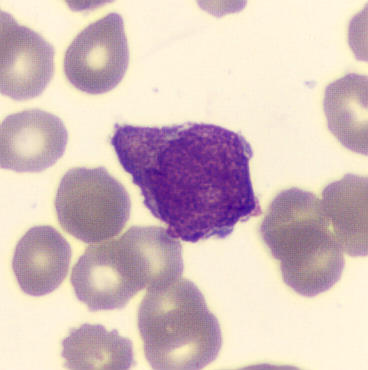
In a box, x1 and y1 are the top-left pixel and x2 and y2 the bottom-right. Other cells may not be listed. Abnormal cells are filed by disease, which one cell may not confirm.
Blood smear, cell morphology.
Acute promyelocytic leukemia (AML-M3) cell: x1=110 y1=117 x2=261 y2=243